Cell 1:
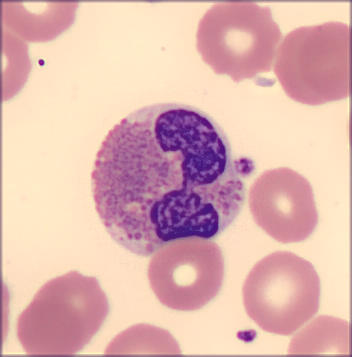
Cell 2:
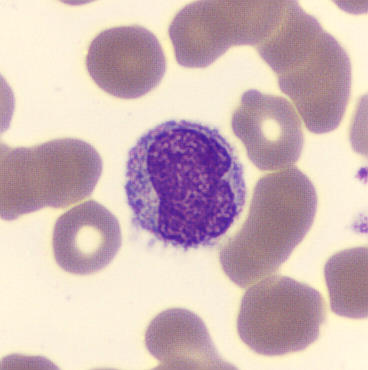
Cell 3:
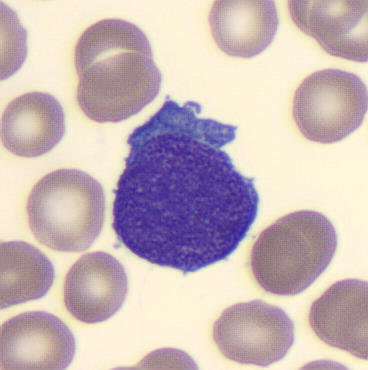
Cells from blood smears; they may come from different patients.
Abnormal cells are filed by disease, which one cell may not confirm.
Cell 1: eosinophil
Cell 2: monocyte
Cell 3: undifferentiated blast